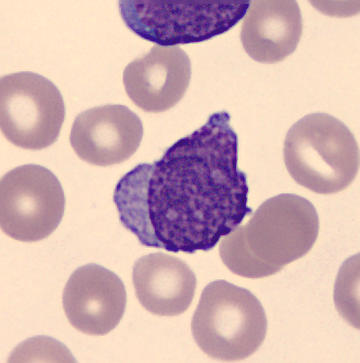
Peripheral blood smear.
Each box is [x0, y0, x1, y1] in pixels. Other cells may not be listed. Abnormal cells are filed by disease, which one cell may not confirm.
Lymphoblast: [112, 112, 251, 256]